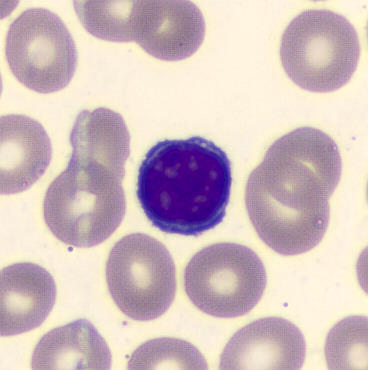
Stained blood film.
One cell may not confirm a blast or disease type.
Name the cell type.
This is a chronic lymphocytic leukemia cell.